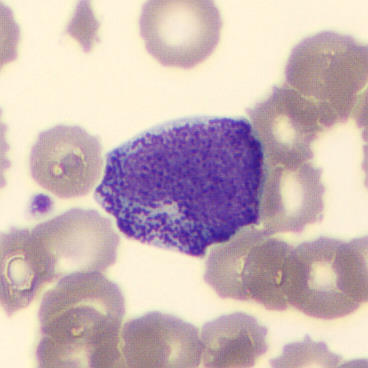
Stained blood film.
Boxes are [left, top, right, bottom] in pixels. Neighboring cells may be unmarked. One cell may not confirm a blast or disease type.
Promyelocyte: [94, 112, 266, 259]